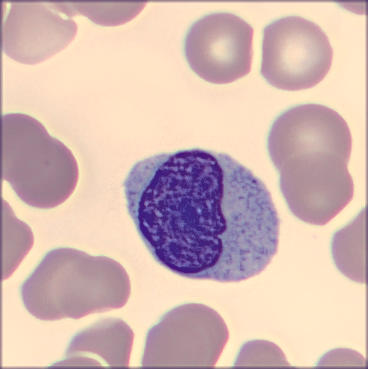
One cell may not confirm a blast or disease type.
Stained blood film.
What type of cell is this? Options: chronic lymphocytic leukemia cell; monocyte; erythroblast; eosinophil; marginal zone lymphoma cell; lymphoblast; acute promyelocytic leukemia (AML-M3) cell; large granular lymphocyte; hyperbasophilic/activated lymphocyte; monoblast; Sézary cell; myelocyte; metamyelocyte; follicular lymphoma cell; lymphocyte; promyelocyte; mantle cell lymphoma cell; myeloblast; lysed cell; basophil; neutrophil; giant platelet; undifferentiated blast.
The cell is a monocyte.